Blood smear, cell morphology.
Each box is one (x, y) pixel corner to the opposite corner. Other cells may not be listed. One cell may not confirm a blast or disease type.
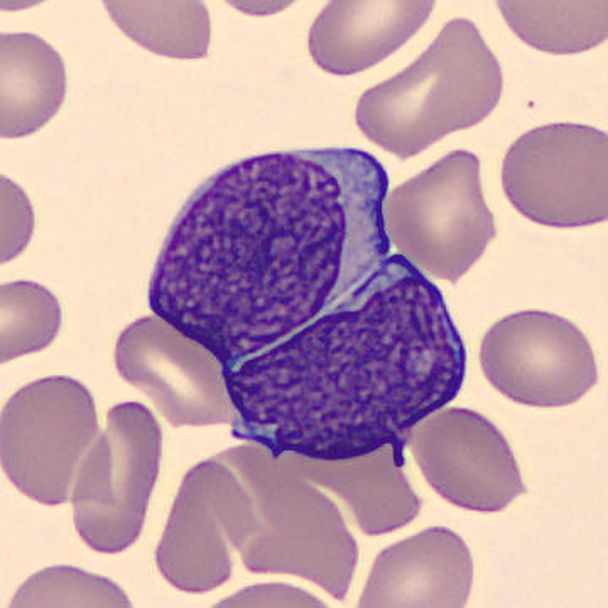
(130, 109) to (402, 361): myeloblast
(210, 257) to (510, 473): undifferentiated blast